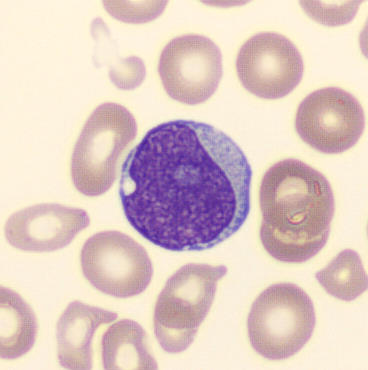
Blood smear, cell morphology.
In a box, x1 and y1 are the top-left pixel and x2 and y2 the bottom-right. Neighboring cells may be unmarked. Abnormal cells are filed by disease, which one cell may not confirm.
Undifferentiated blast: x1=116 y1=115 x2=256 y2=255